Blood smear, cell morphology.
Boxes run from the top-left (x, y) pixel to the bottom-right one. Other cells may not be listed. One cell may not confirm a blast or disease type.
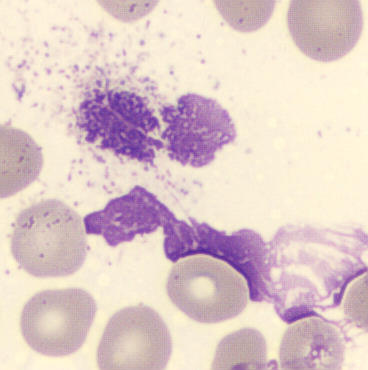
Lysed cell: (51, 69) to (237, 166)
Lysed cell: (72, 183) to (360, 299)